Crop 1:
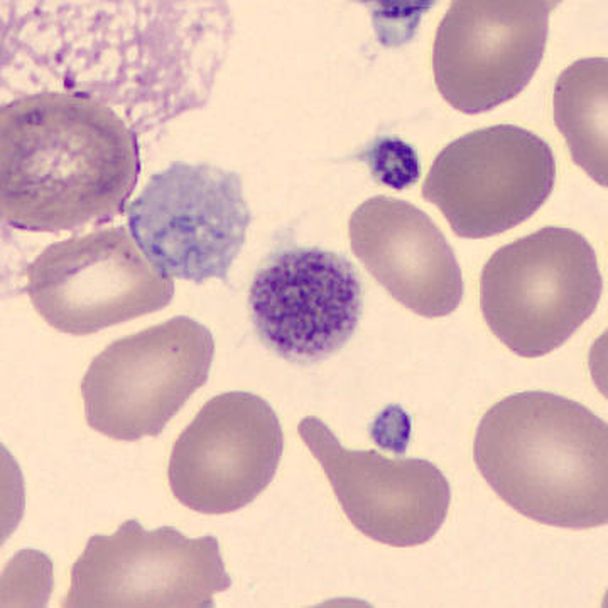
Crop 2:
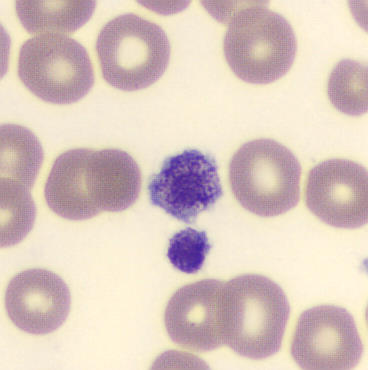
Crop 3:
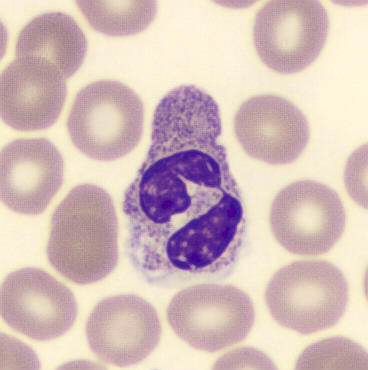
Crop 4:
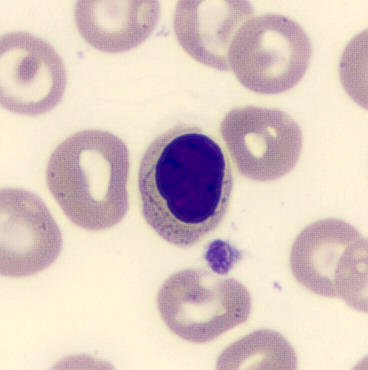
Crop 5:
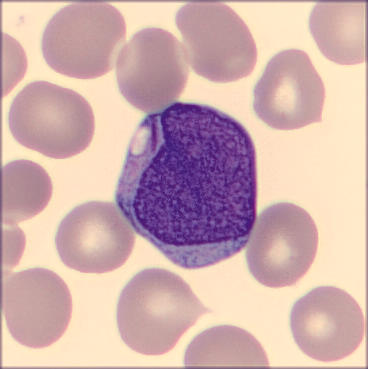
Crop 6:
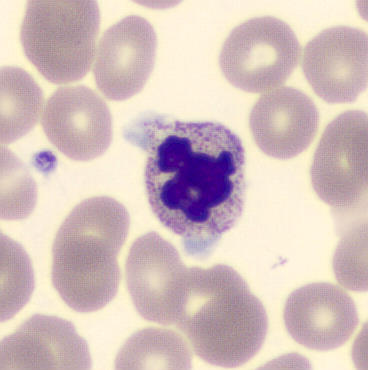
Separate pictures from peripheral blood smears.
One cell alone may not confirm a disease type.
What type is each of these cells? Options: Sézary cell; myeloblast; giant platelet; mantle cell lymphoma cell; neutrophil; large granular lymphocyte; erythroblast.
Crop 1: giant platelet
Crop 2: giant platelet
Crop 3: neutrophil
Crop 4: erythroblast
Crop 5: myeloblast
Crop 6: neutrophil